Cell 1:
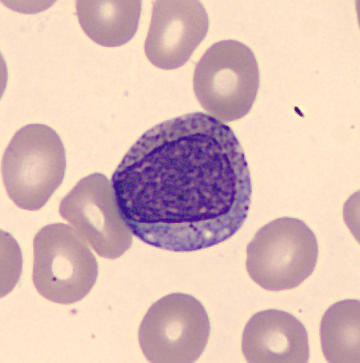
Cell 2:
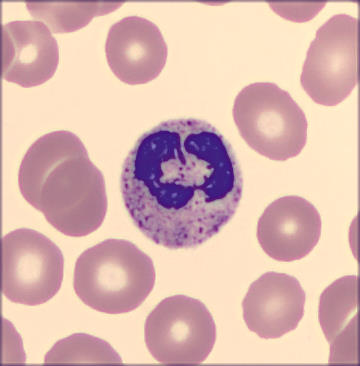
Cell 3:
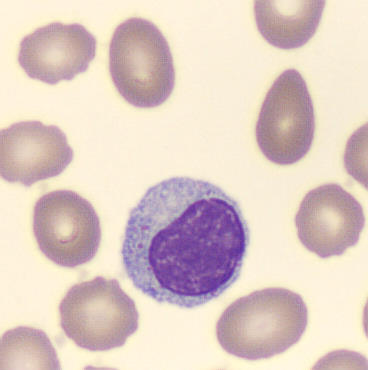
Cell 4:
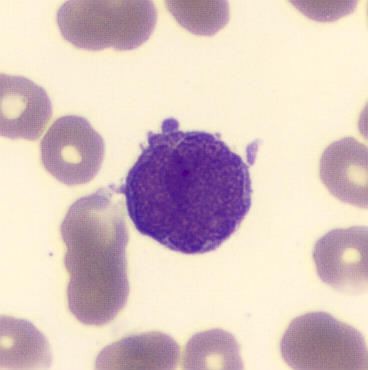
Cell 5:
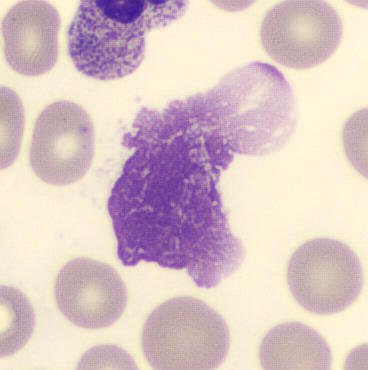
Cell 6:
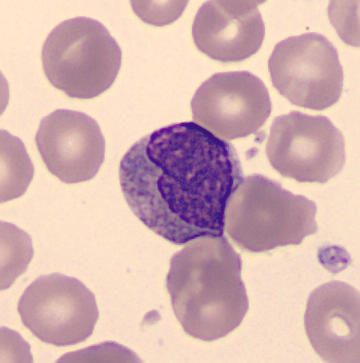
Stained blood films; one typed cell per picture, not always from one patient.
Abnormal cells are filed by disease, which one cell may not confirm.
Cell 1: myelocyte
Cell 2: neutrophil
Cell 3: large granular lymphocyte
Cell 4: acute promyelocytic leukemia (AML-M3) cell
Cell 5: lysed cell
Cell 6: metamyelocyte